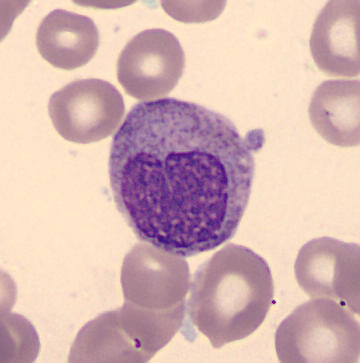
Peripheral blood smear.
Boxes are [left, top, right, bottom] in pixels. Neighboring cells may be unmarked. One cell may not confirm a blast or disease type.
Myelocyte: [105, 96, 255, 257]